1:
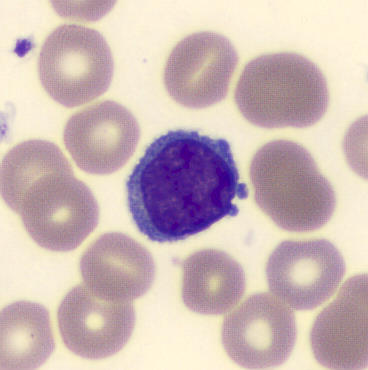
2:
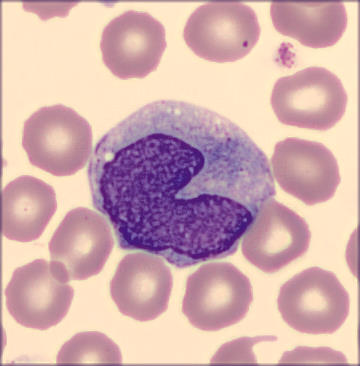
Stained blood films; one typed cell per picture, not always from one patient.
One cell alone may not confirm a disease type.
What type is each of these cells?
1: lymphocyte
2: monocyte